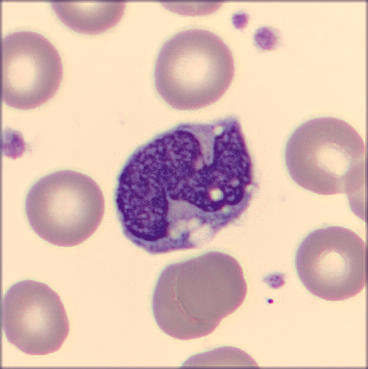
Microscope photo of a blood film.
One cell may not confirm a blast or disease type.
Cell type: monocyte.